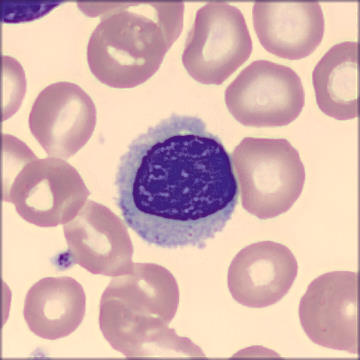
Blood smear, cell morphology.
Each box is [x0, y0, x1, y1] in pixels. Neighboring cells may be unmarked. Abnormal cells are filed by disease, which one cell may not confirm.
[1, 0, 81, 26]: large granular lymphocyte
[113, 115, 240, 250]: large granular lymphocyte